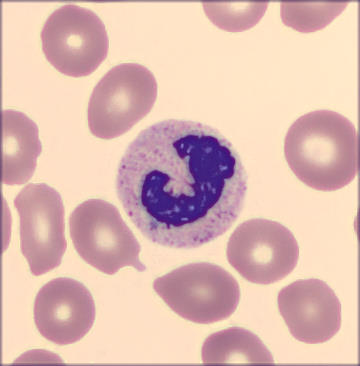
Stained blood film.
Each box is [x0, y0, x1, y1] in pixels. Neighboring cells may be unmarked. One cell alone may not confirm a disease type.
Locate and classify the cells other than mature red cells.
Neutrophil: [115, 117, 248, 250]